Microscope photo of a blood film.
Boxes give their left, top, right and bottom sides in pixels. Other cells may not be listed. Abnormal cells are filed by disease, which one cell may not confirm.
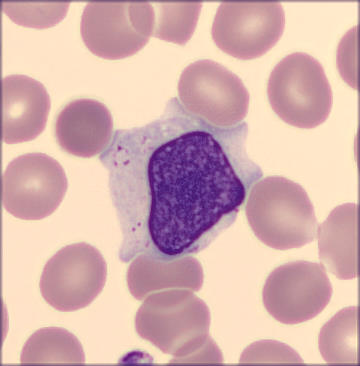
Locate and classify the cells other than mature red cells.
Large granular lymphocyte: left=100, top=100, right=256, bottom=262
Large granular lymphocyte: left=114, top=348, right=159, bottom=364